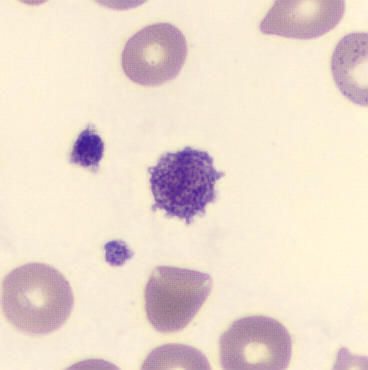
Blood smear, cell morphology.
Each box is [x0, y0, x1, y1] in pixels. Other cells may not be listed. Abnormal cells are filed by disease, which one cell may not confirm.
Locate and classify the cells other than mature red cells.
Giant platelet: [147, 143, 223, 223]